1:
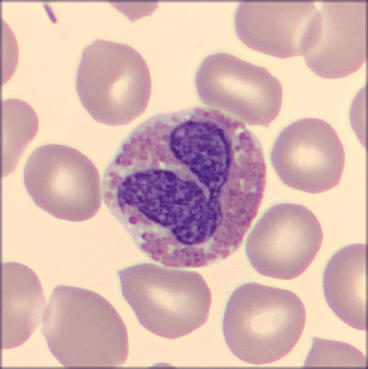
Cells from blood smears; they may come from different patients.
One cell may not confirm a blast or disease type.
Eosinophil.
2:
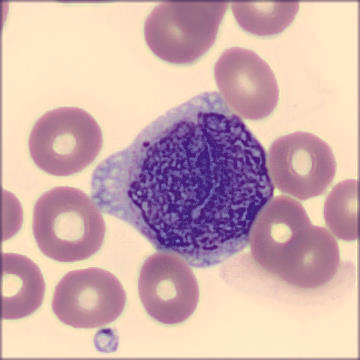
Acute promyelocytic leukemia (AML-M3) cell.
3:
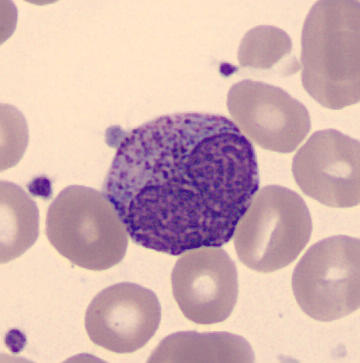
Metamyelocyte.
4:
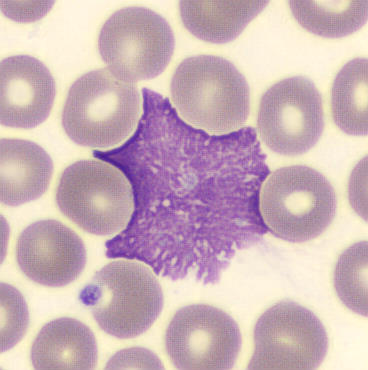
Lysed cell.
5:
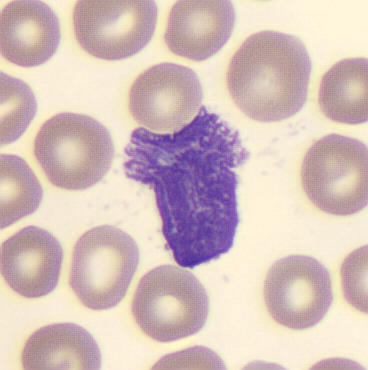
Lysed cell.
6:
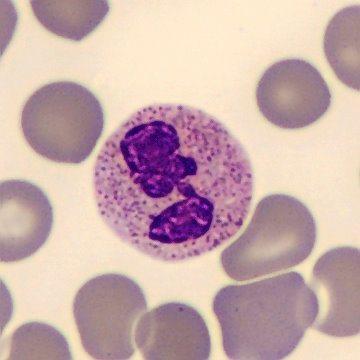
Neutrophil.